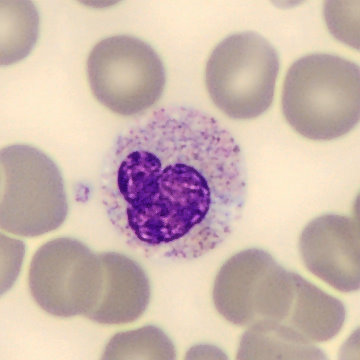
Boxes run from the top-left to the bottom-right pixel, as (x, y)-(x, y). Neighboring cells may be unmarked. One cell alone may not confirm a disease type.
Peripheral blood smear.
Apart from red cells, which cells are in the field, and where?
Neutrophil: (96, 103)-(250, 265)